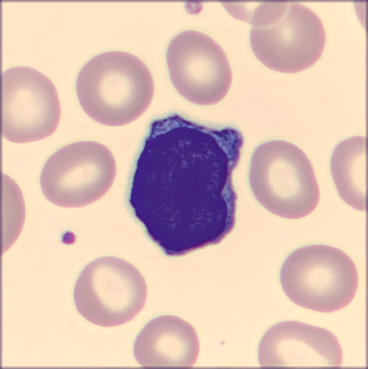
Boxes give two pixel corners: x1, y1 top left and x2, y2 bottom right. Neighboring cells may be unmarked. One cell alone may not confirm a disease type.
Blood smear, cell morphology.
Sézary cell: x1=125 y1=109 x2=244 y2=255